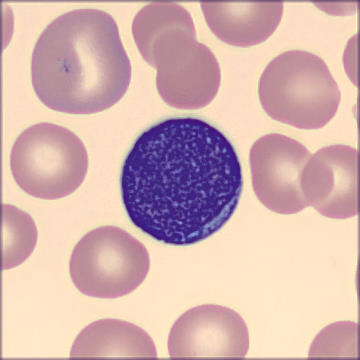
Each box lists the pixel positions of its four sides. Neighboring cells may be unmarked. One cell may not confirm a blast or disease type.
Blood smear, cell morphology.
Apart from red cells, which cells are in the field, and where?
Myeloblast: left=118, top=115, right=245, bottom=247